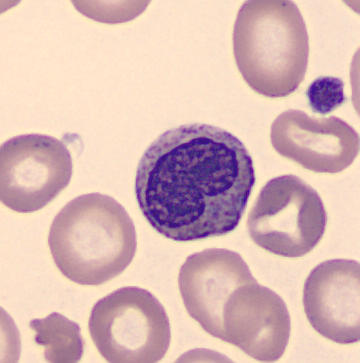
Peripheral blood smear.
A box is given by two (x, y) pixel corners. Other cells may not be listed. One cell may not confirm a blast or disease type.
Metamyelocyte: (132, 121)-(256, 243)